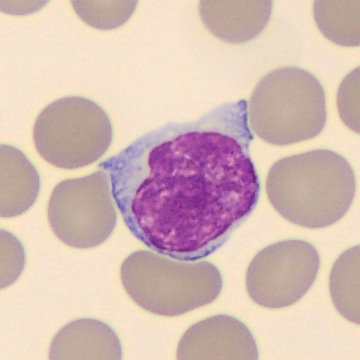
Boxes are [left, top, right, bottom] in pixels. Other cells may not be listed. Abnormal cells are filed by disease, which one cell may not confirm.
Blood smear, cell morphology.
[103, 102, 263, 266]: chronic lymphocytic leukemia cell